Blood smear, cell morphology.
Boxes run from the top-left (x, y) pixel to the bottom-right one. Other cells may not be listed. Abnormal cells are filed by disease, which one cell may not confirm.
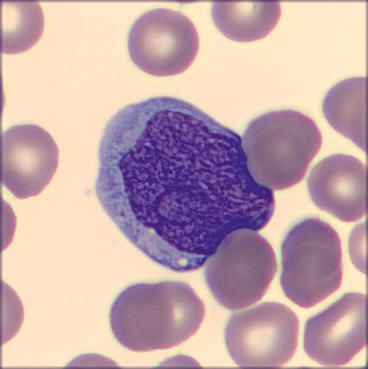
(94, 93) to (270, 272): lymphoblast